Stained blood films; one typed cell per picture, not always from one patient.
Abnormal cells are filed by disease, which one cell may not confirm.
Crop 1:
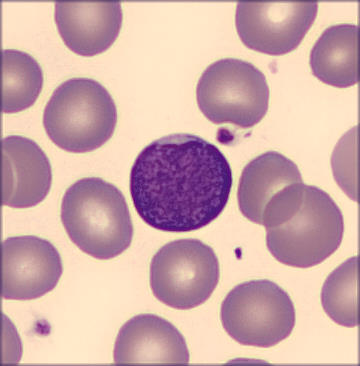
Follicular lymphoma cell.
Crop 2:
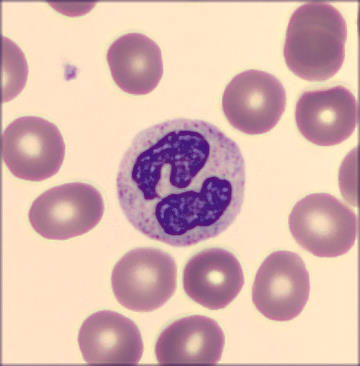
Neutrophil.
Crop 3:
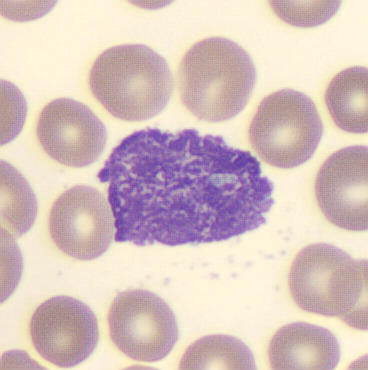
Lysed cell.
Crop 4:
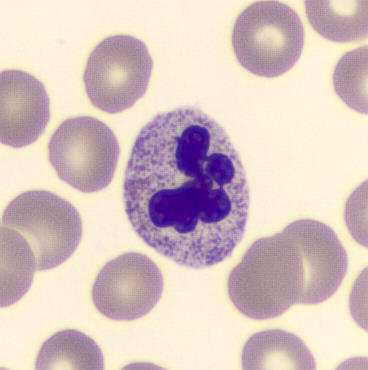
Neutrophil.